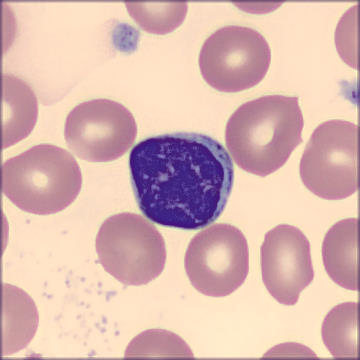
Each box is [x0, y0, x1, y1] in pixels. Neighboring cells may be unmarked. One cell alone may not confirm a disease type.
Stained blood film.
[127, 129, 235, 230]: chronic lymphocytic leukemia cell